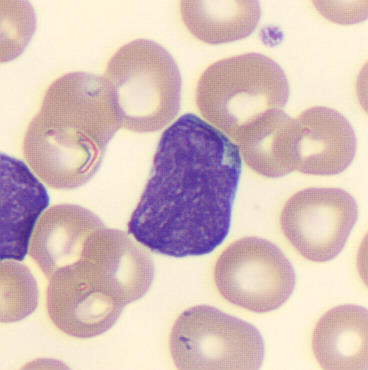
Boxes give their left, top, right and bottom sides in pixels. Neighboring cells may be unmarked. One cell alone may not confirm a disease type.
Blood smear, cell morphology.
Lymphoblast: left=127, top=112, right=244, bottom=260